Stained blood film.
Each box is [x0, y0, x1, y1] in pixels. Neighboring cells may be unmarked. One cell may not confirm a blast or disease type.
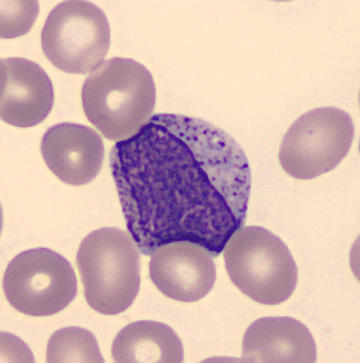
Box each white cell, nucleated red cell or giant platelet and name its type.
Myelocyte: [107, 112, 252, 260]